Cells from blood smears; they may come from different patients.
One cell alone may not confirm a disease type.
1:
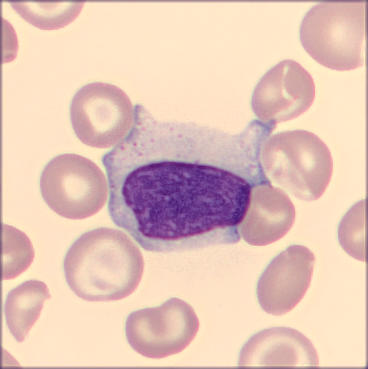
Large granular lymphocyte.
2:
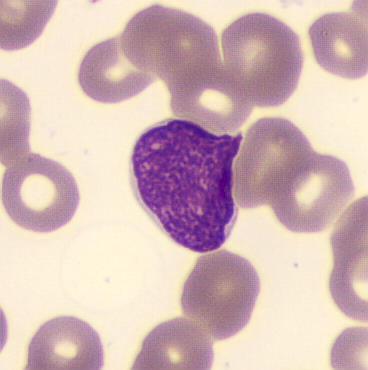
Myeloblast.
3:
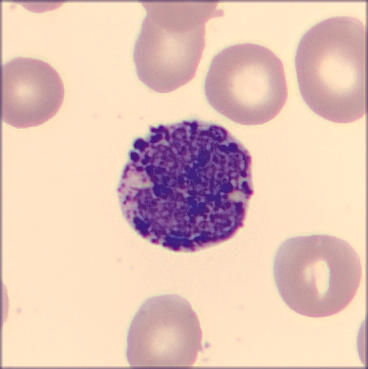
Basophil.